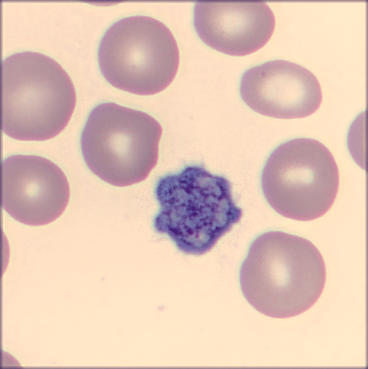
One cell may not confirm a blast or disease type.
Peripheral blood smear.
Classified as a giant platelet.